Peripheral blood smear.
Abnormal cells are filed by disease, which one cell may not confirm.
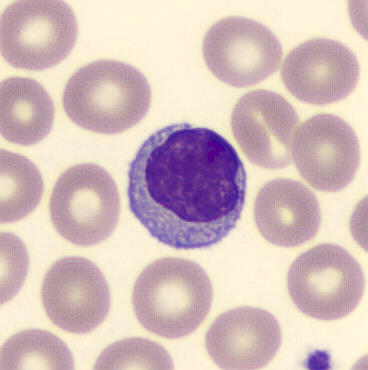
Classified as a lymphocyte.